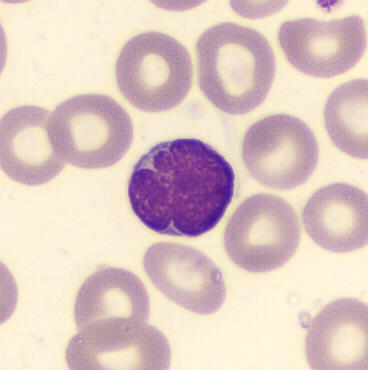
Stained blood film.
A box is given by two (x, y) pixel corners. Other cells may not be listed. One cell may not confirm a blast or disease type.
Mantle cell lymphoma cell: (126, 135)-(236, 240)